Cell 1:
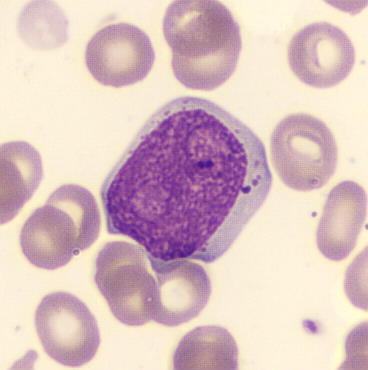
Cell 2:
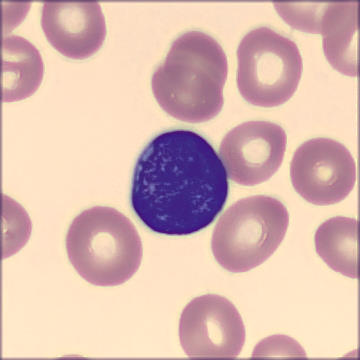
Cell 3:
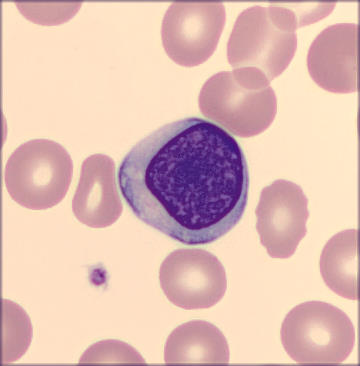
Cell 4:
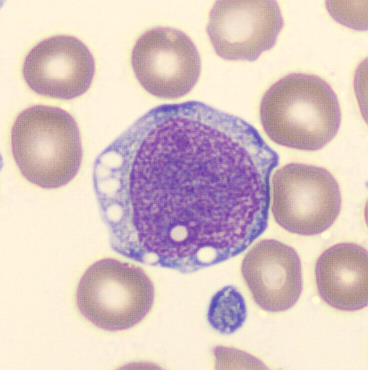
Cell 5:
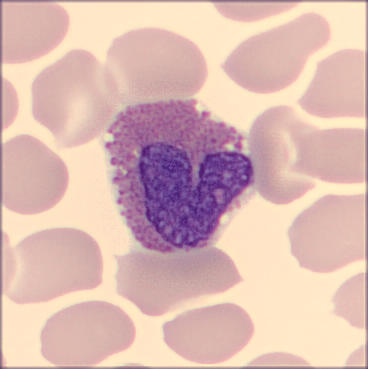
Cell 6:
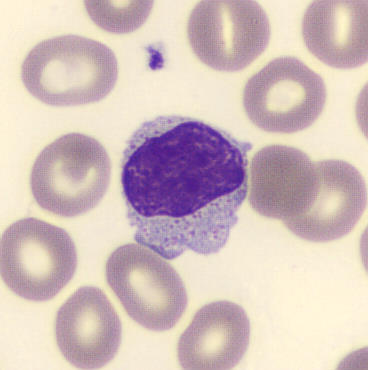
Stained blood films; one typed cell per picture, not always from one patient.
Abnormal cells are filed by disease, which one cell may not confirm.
Cell 1: lymphoblast
Cell 2: undifferentiated blast
Cell 3: lymphocyte
Cell 4: monoblast
Cell 5: eosinophil
Cell 6: large granular lymphocyte